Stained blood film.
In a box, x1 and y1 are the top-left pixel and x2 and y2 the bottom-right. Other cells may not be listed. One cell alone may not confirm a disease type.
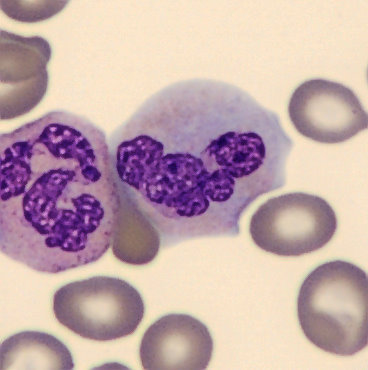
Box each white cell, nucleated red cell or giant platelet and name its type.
Neutrophil: x1=0 y1=109 x2=119 y2=274
Neutrophil: x1=108 y1=77 x2=289 y2=256